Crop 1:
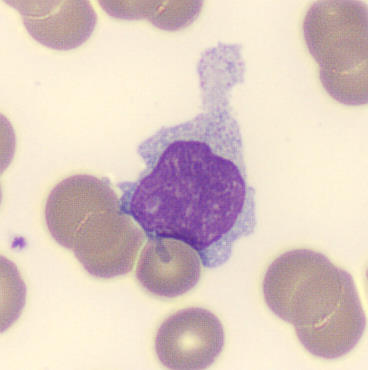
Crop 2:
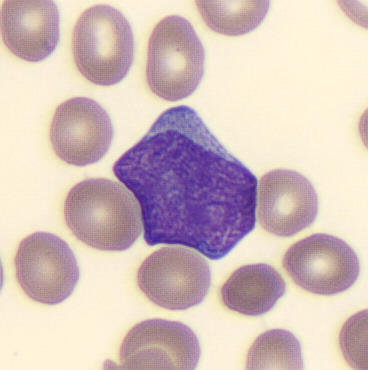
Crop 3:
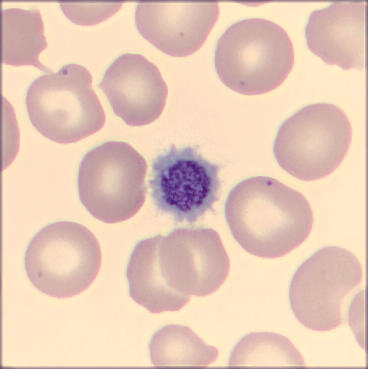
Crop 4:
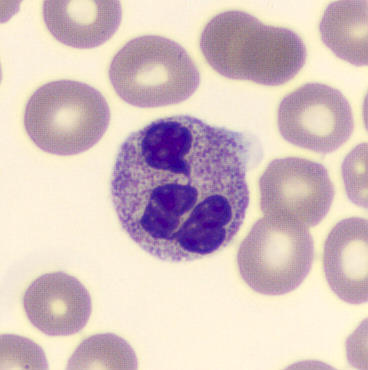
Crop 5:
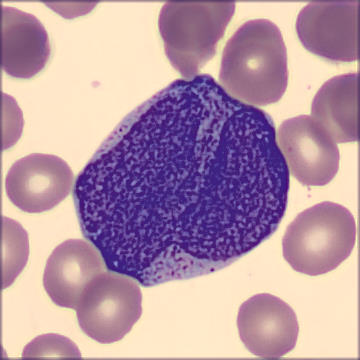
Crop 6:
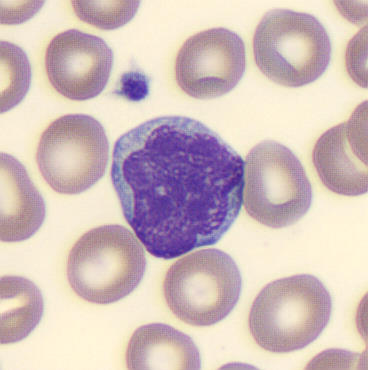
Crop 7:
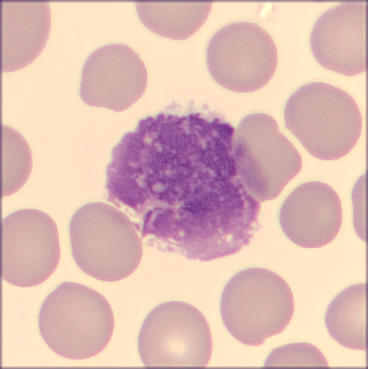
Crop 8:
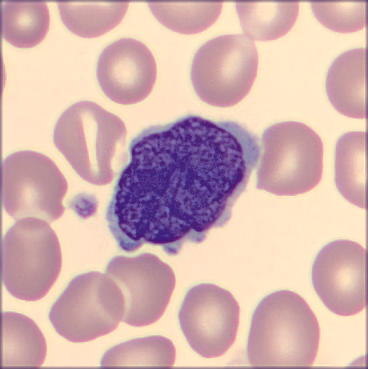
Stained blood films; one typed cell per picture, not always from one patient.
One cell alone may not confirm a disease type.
Crop 1: large granular lymphocyte
Crop 2: myeloblast
Crop 3: giant platelet
Crop 4: neutrophil
Crop 5: acute promyelocytic leukemia (AML-M3) cell
Crop 6: lymphoblast
Crop 7: lysed cell
Crop 8: Sézary cell